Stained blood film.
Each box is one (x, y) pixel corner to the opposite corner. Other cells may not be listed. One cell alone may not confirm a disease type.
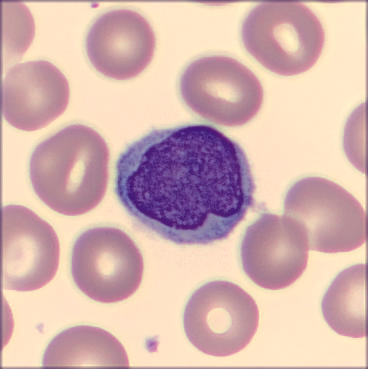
(113, 122) to (256, 247): lymphocyte